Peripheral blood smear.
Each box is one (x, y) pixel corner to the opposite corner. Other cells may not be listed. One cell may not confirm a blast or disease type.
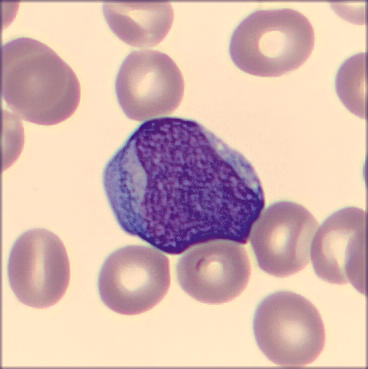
(99, 114) to (264, 258): hyperbasophilic/activated lymphocyte